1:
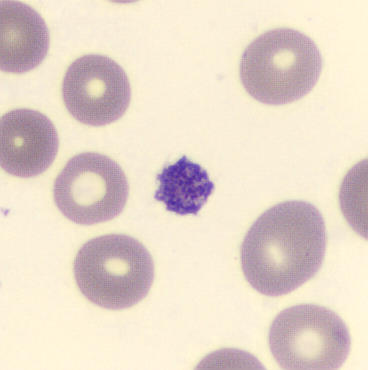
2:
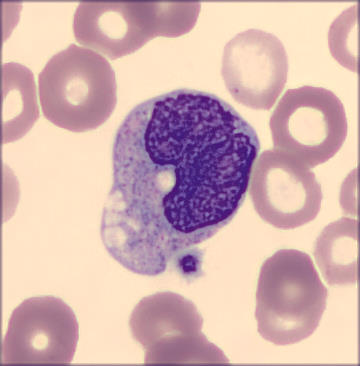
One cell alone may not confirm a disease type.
Cells from blood smears; they may come from different patients.
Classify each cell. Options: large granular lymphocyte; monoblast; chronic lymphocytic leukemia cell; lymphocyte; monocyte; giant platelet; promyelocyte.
1: giant platelet
2: monocyte